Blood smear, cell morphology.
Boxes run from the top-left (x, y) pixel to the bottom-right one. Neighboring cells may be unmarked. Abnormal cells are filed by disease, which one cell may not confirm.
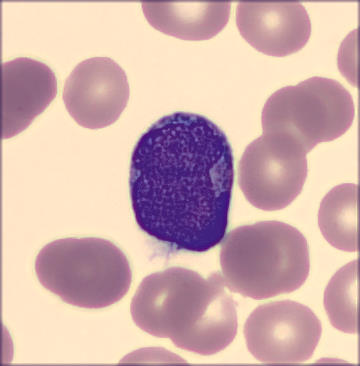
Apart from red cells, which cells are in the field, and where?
Acute promyelocytic leukemia (AML-M3) cell: (126, 108) to (235, 255)